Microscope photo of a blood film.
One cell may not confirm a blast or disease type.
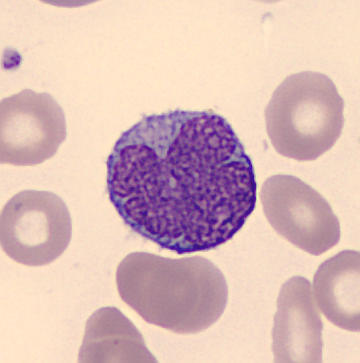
Mantle cell lymphoma cell.